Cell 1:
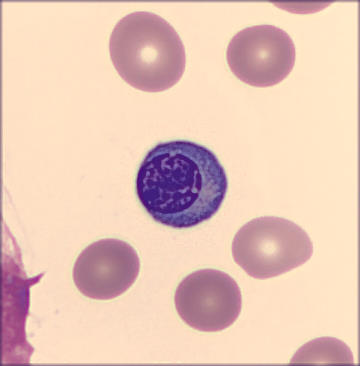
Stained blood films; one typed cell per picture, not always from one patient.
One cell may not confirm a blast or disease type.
Erythroblast.
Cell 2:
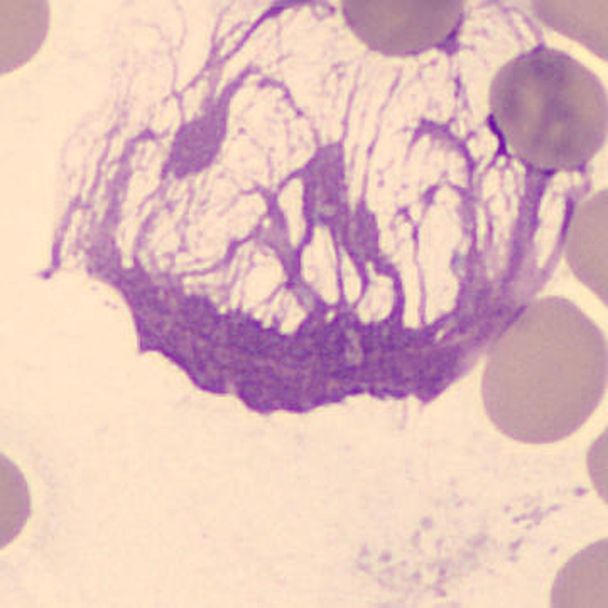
Lysed cell.
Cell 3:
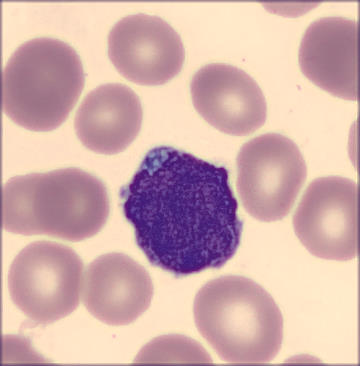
Acute promyelocytic leukemia (AML-M3) cell.
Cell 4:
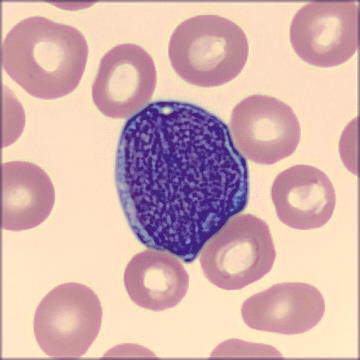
Undifferentiated blast.